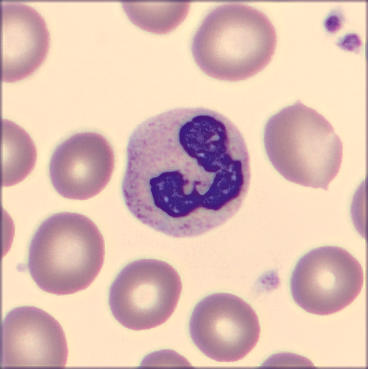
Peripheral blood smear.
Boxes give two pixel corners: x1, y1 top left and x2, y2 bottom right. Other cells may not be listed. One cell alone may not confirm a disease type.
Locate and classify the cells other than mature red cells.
Neutrophil: x1=120 y1=104 x2=251 y2=241